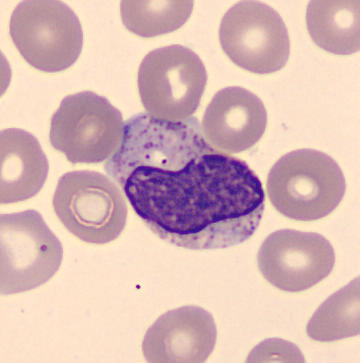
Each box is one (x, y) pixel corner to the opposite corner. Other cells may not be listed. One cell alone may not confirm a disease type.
Microscope photo of a blood film.
(104, 112) to (266, 253): metamyelocyte